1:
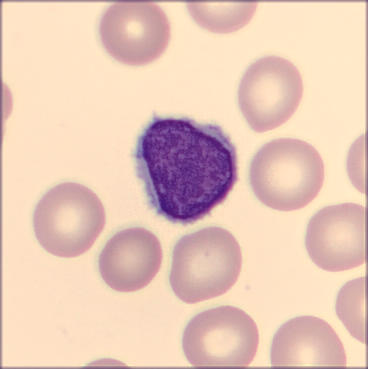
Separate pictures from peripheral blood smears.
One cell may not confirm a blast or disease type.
Marginal zone lymphoma cell.
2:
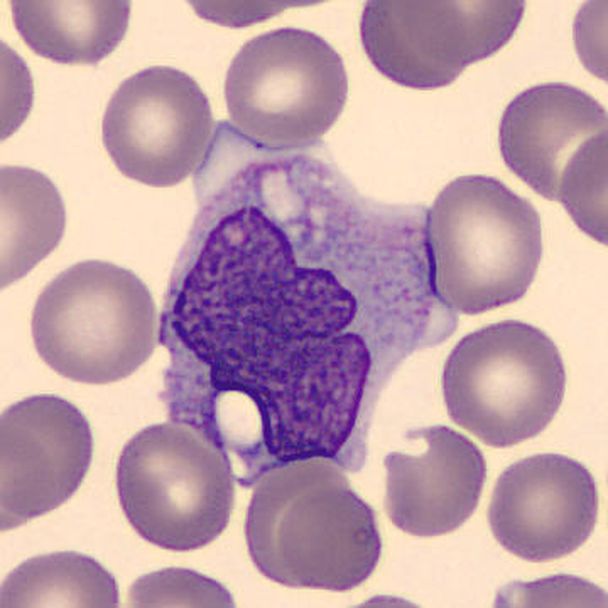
Monocyte.
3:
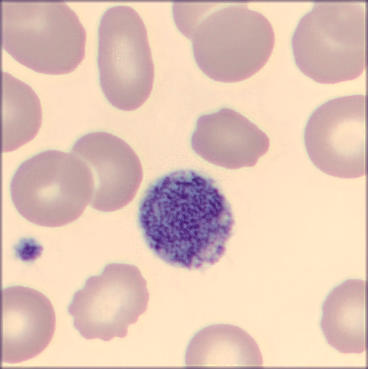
Giant platelet.